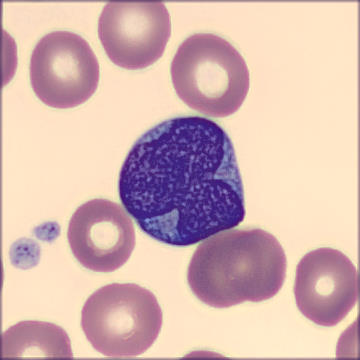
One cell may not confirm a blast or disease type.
Stained blood film.
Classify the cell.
Myeloblast.